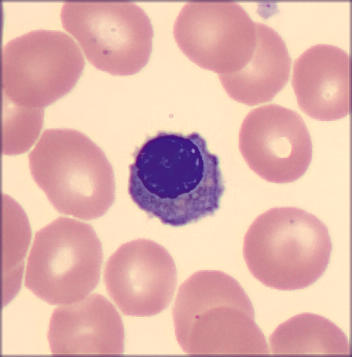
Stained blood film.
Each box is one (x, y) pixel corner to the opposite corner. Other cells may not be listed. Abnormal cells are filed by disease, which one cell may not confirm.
Erythroblast: (128, 128) to (223, 227)